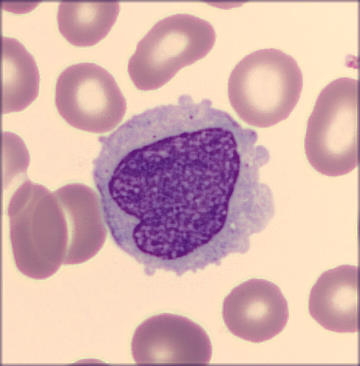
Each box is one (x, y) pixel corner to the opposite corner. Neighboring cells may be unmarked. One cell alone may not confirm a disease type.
Stained blood film.
Monocyte: (91, 97) to (271, 275)